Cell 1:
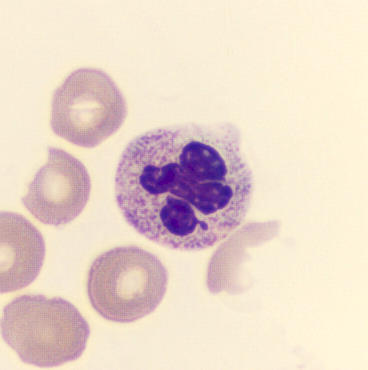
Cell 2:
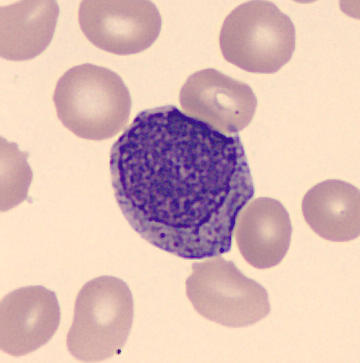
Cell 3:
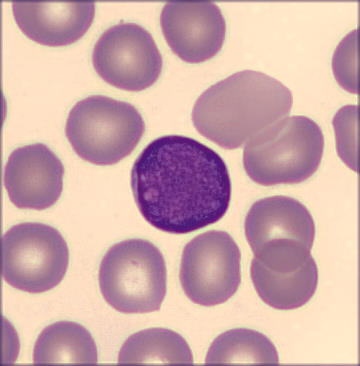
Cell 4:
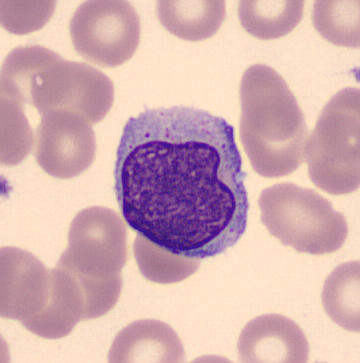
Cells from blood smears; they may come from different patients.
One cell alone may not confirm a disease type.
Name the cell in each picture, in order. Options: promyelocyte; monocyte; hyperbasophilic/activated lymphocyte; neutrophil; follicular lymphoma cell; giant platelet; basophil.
Cell 1: neutrophil
Cell 2: promyelocyte
Cell 3: follicular lymphoma cell
Cell 4: hyperbasophilic/activated lymphocyte